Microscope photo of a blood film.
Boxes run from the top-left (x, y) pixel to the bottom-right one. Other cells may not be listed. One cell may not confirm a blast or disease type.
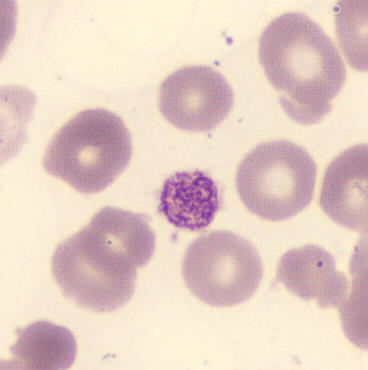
Giant platelet: (152, 152) to (227, 229)